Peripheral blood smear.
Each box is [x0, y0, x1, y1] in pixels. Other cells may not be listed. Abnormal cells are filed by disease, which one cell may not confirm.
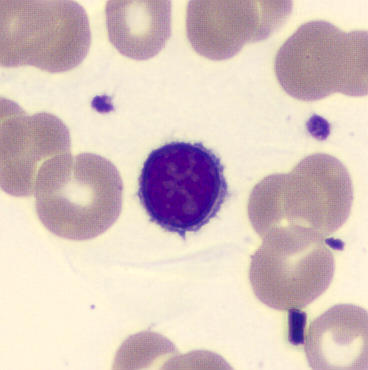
Lymphocyte: [135, 136, 230, 238]